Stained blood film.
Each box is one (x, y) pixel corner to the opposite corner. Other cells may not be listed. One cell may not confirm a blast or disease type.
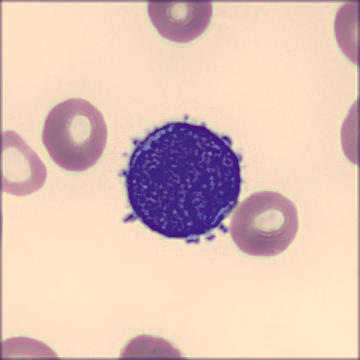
Undifferentiated blast: (121, 116) to (243, 241)